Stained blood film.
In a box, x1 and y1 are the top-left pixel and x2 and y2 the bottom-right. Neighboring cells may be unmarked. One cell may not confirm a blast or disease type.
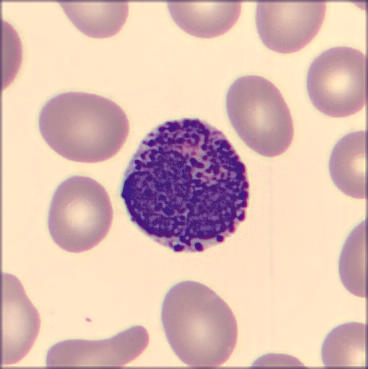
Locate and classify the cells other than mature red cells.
Basophil: x1=118 y1=116 x2=253 y2=256